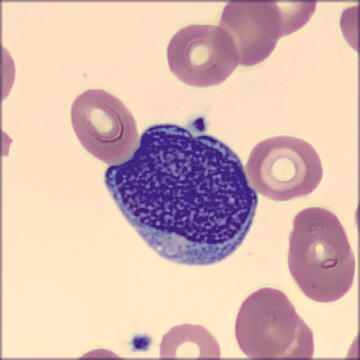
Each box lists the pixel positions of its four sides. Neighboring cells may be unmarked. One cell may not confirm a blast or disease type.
Stained blood film.
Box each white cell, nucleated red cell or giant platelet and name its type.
Undifferentiated blast: left=103, top=118, right=258, bottom=267